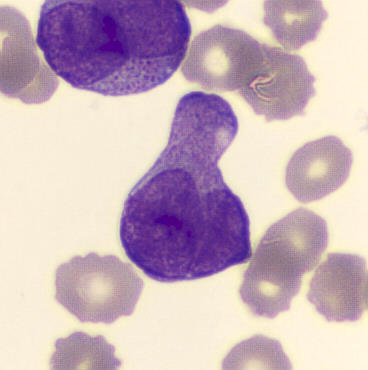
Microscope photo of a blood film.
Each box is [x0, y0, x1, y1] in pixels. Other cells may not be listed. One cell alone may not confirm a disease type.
Acute promyelocytic leukemia (AML-M3) cell: [30, 0, 180, 66]
Acute promyelocytic leukemia (AML-M3) cell: [110, 82, 272, 270]